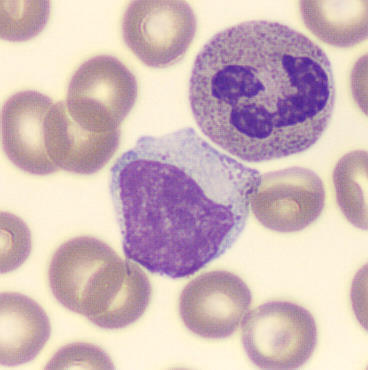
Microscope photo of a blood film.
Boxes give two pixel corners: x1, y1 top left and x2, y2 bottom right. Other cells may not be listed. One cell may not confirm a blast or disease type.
x1=106 y1=126 x2=257 y2=281: large granular lymphocyte